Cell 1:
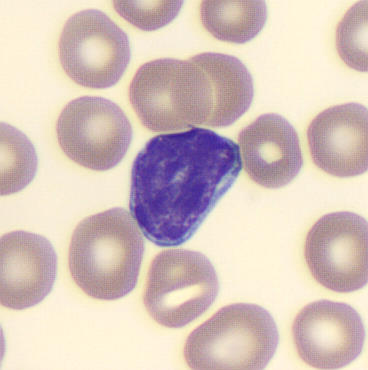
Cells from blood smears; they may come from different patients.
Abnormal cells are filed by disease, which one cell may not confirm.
Chronic lymphocytic leukemia cell.
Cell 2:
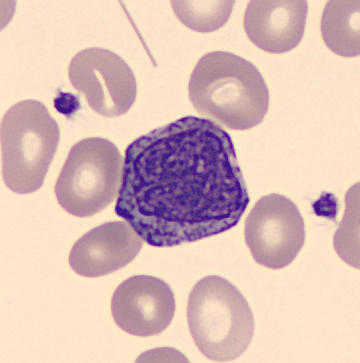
Myelocyte.
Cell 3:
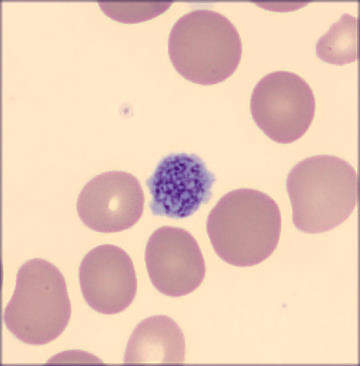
Giant platelet.
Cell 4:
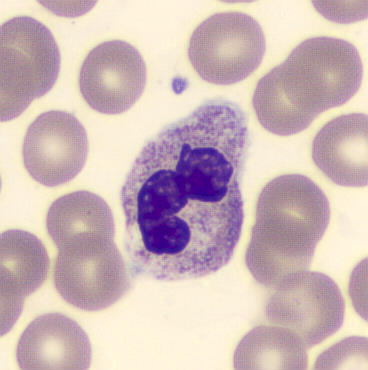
Neutrophil.